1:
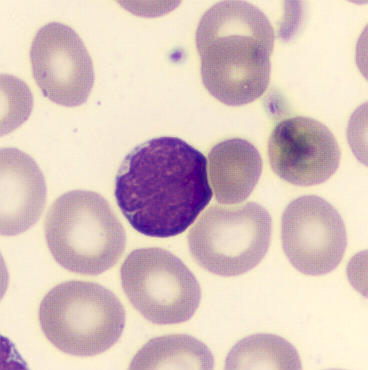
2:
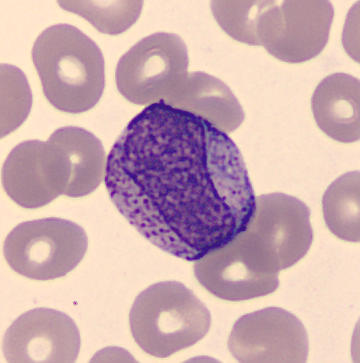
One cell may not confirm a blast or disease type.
Stained blood films; one typed cell per picture, not always from one patient.
1: mantle cell lymphoma cell
2: myelocyte